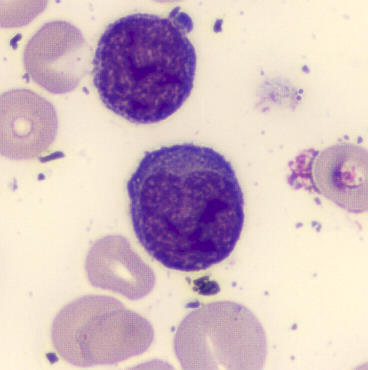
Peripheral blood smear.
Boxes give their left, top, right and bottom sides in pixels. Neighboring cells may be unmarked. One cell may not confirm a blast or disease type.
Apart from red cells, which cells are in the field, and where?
Lymphoblast: left=90, top=8, right=200, bottom=128
Lymphoblast: left=124, top=140, right=249, bottom=272